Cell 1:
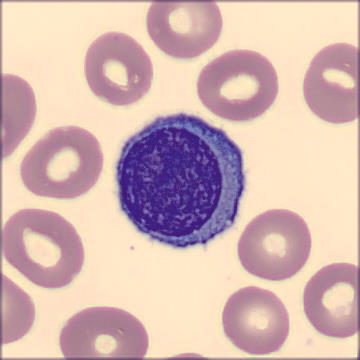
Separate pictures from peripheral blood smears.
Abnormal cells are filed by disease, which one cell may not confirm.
Mantle cell lymphoma cell.
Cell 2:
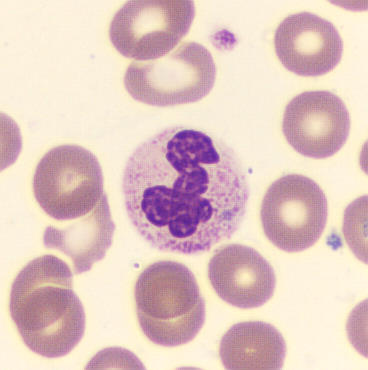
Neutrophil.
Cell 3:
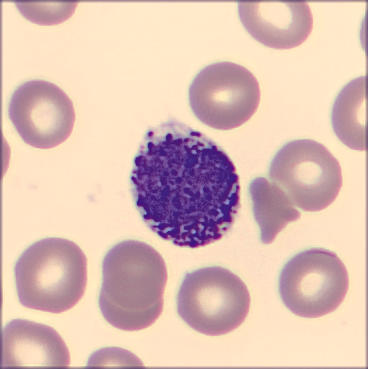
Basophil.
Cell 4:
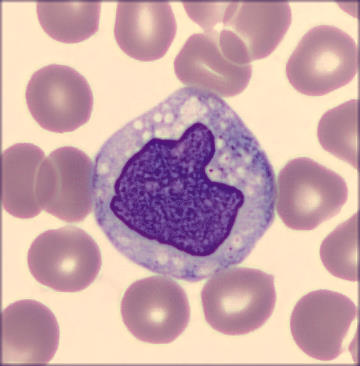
Monocyte.
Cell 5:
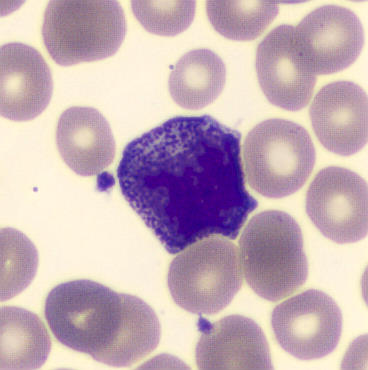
Promyelocyte.
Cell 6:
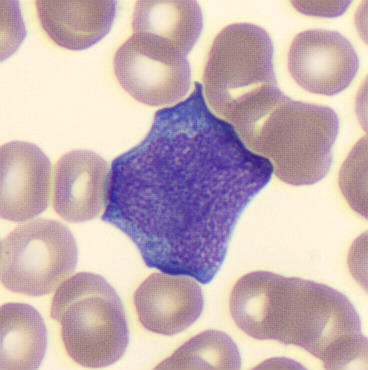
Monoblast.
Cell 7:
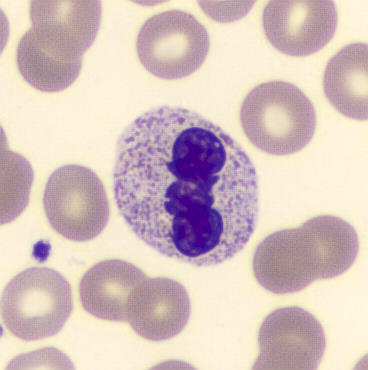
Neutrophil.
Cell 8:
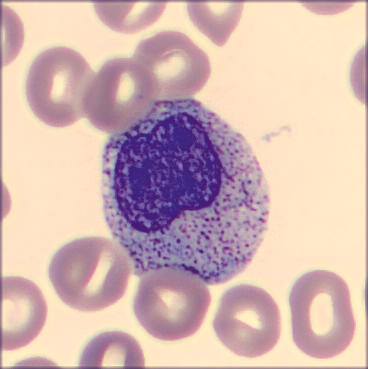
Myelocyte.